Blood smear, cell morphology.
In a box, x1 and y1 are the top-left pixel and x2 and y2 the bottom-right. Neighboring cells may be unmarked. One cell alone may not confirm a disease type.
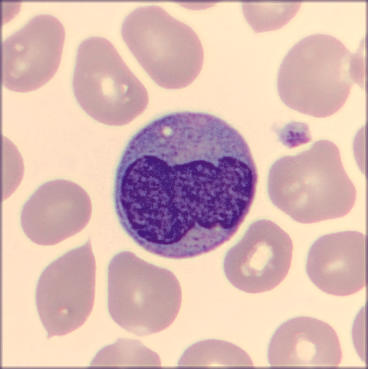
x1=112 y1=107 x2=258 y2=260: monocyte